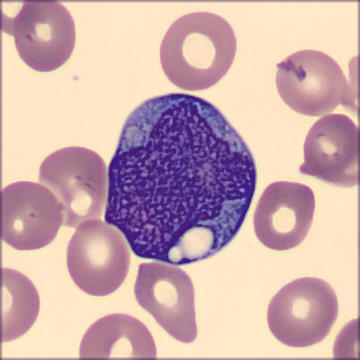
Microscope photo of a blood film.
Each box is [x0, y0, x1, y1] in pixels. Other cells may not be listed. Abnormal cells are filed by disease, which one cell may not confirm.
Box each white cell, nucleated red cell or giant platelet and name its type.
Acute promyelocytic leukemia (AML-M3) cell: [104, 91, 259, 265]